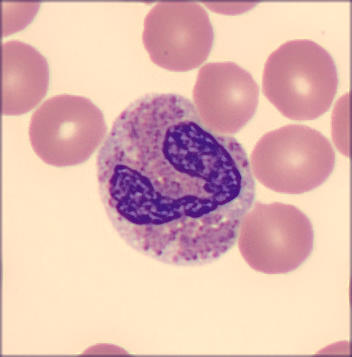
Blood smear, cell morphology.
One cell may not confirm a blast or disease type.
Eosinophil.